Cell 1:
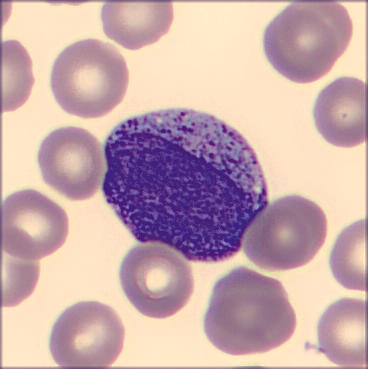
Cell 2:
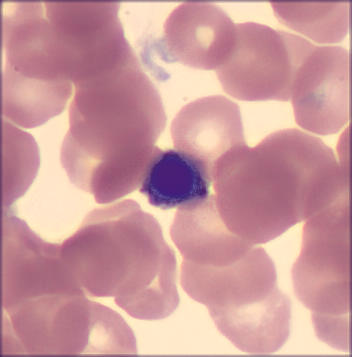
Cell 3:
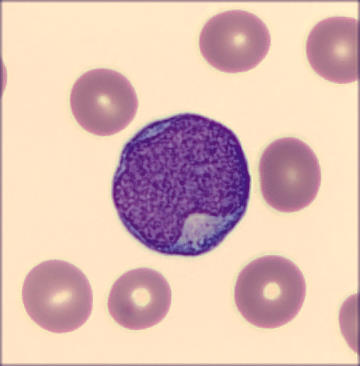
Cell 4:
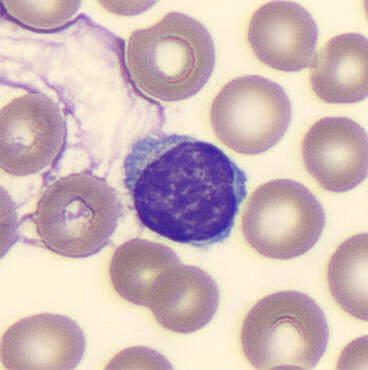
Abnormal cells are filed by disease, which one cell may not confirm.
Separate pictures from peripheral blood smears.
Cell 1: promyelocyte
Cell 2: erythroblast
Cell 3: lymphoblast
Cell 4: chronic lymphocytic leukemia cell